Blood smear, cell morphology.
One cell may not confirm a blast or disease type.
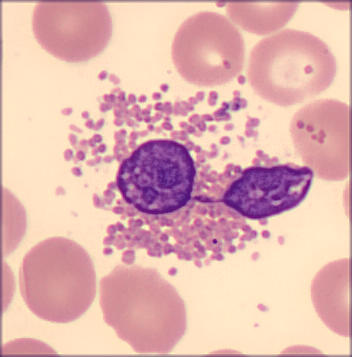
Classified as an eosinophil.